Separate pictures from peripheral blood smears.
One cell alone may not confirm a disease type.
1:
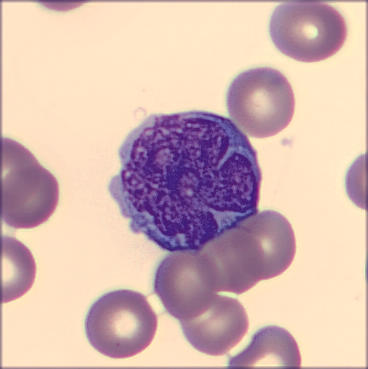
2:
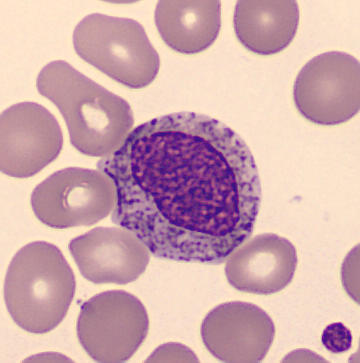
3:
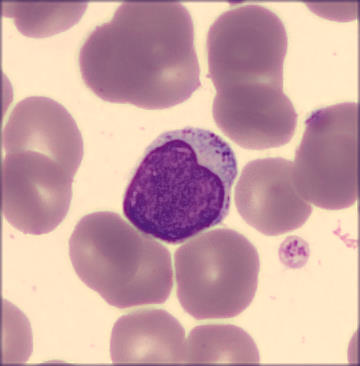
1: lymphoblast
2: myelocyte
3: large granular lymphocyte